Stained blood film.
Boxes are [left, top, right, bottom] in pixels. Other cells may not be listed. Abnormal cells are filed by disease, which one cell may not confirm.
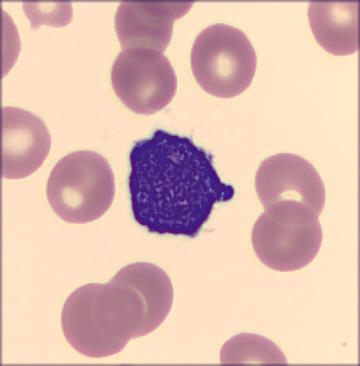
Lymphoblast: [125, 126, 232, 240]